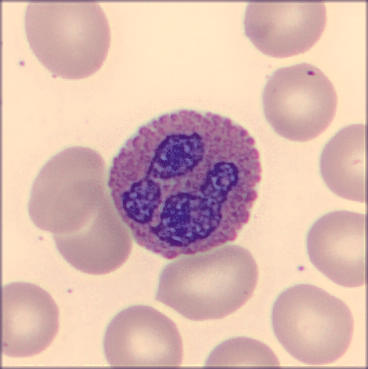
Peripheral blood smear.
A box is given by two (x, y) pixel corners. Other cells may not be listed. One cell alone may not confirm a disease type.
Eosinophil: (106, 105)-(262, 258)